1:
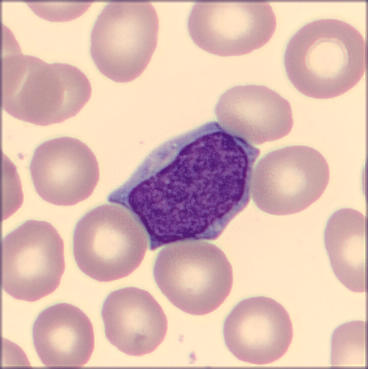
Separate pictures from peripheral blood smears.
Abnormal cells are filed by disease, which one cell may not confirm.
Lymphocyte.
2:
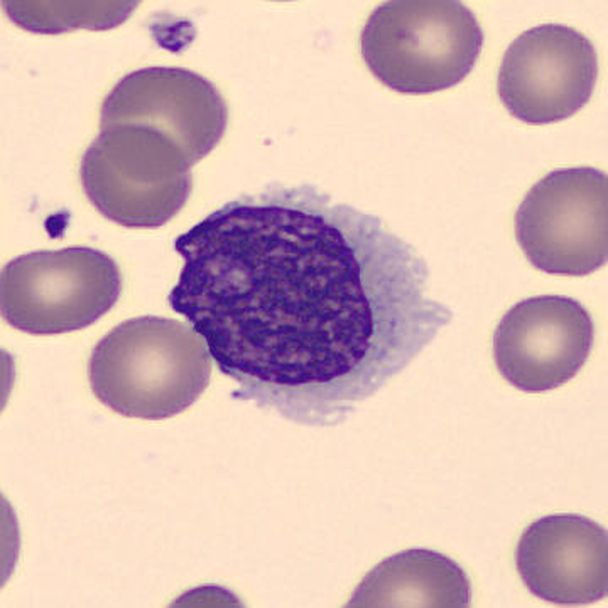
Marginal zone lymphoma cell.
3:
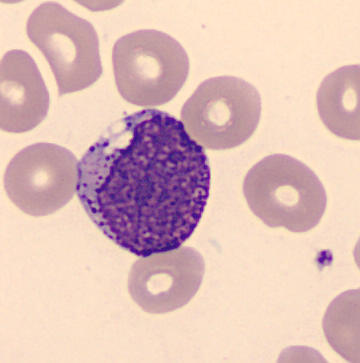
Promyelocyte.